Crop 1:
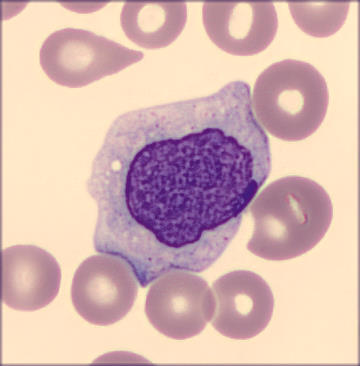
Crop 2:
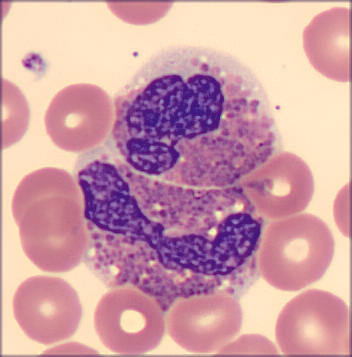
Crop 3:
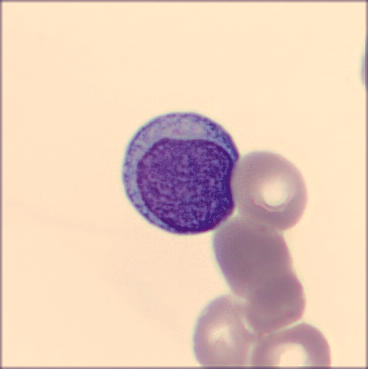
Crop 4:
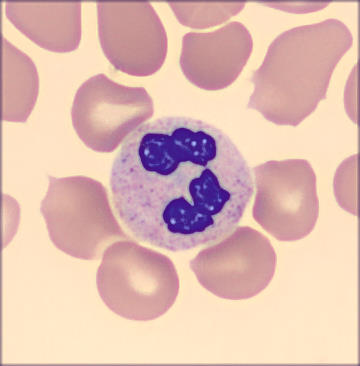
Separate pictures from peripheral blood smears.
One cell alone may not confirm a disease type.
Crop 1: monocyte
Crop 2: eosinophil
Crop 3: lymphocyte
Crop 4: neutrophil